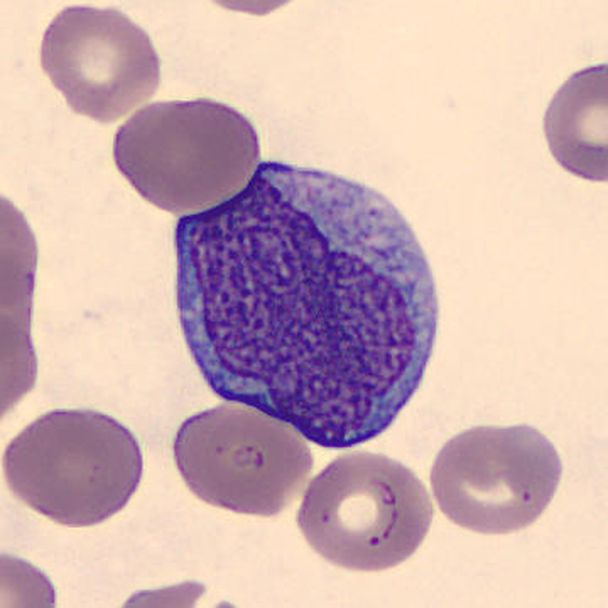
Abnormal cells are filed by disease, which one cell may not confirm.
Stained blood film.
The cell is a myeloblast.